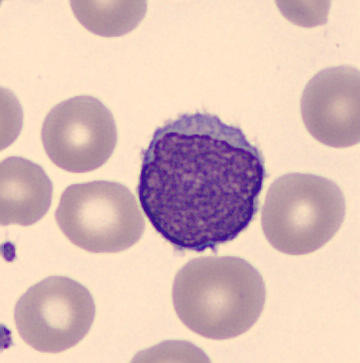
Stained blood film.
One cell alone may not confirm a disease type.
This is a mantle cell lymphoma cell.